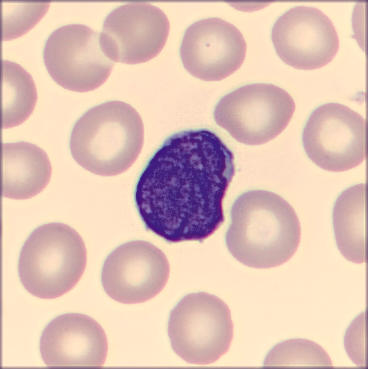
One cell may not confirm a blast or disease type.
Stained blood film.
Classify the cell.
The cell is a Sézary cell.